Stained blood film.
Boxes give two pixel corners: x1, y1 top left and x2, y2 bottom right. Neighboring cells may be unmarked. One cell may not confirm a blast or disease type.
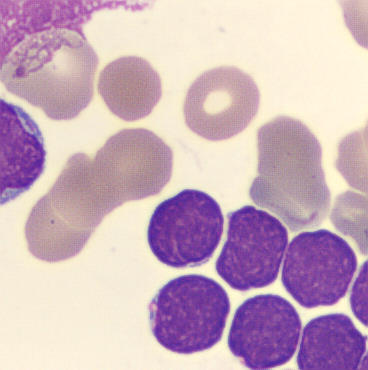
5 cells are marked: follicular lymphoma cell (5).
Follicular lymphoma cell: x1=146 y1=189 x2=223 y2=268
Follicular lymphoma cell: x1=147 y1=271 x2=229 y2=353
Follicular lymphoma cell: x1=216 y1=204 x2=287 y2=292
Follicular lymphoma cell: x1=221 y1=277 x2=291 y2=352
Follicular lymphoma cell: x1=281 y1=229 x2=355 y2=308